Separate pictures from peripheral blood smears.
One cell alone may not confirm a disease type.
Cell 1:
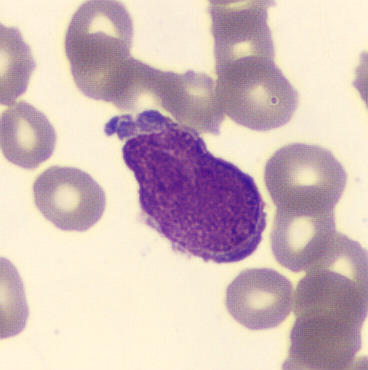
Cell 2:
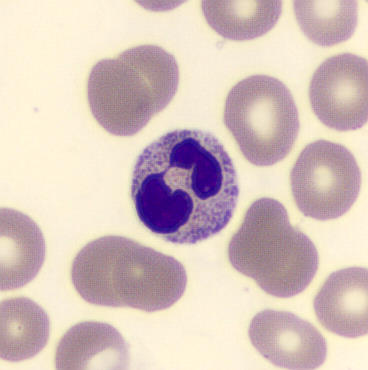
Cell 1: acute promyelocytic leukemia (AML-M3) cell
Cell 2: neutrophil